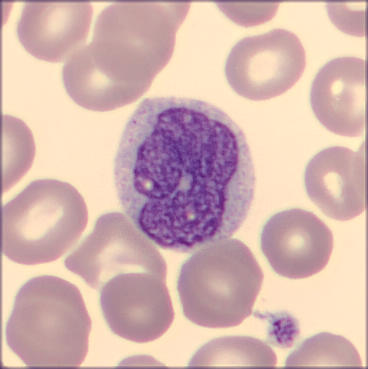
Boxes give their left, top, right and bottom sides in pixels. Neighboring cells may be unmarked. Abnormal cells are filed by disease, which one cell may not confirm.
Stained blood film.
left=111, top=96, right=256, bottom=253: monocyte